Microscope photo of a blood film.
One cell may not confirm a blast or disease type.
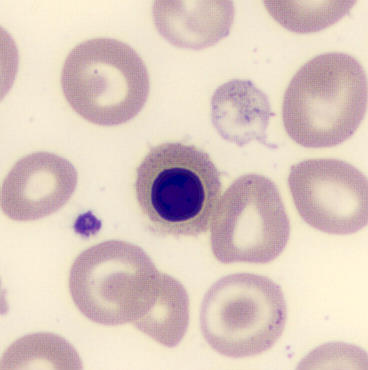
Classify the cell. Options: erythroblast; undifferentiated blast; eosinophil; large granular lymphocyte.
Erythroblast.